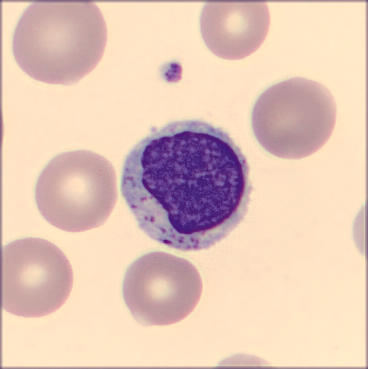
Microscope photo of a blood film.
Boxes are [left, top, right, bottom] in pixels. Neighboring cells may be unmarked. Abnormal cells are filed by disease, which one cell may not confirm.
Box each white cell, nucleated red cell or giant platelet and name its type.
Large granular lymphocyte: [119, 117, 251, 251]